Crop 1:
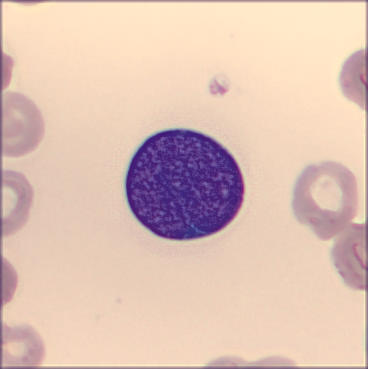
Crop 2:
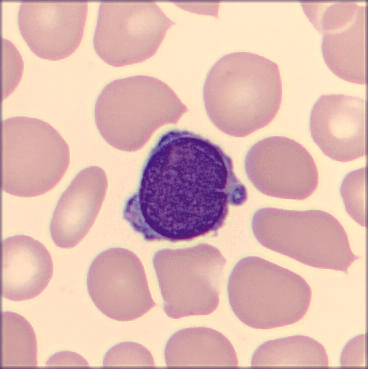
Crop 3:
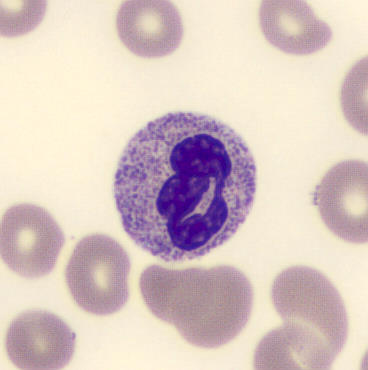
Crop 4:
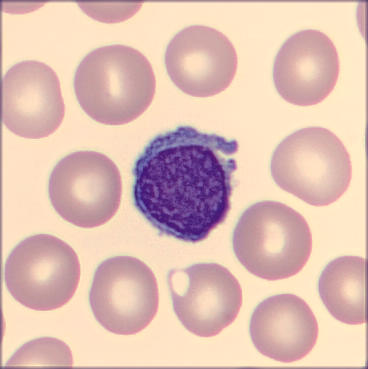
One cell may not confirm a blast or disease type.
Separate pictures from peripheral blood smears.
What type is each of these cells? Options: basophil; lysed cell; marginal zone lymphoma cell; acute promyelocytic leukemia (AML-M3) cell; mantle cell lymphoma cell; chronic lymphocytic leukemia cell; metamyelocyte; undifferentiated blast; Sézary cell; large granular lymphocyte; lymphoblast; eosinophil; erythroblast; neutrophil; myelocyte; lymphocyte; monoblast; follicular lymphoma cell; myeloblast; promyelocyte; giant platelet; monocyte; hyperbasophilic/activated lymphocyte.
Crop 1: lymphoblast
Crop 2: Sézary cell
Crop 3: neutrophil
Crop 4: lymphocyte